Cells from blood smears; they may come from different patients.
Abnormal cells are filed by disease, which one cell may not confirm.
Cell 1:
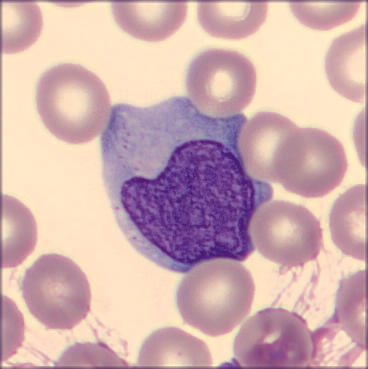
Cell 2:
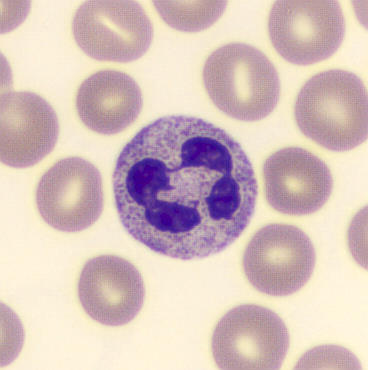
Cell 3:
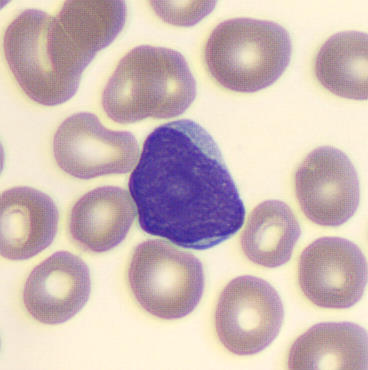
Cell 1: hyperbasophilic/activated lymphocyte
Cell 2: neutrophil
Cell 3: undifferentiated blast